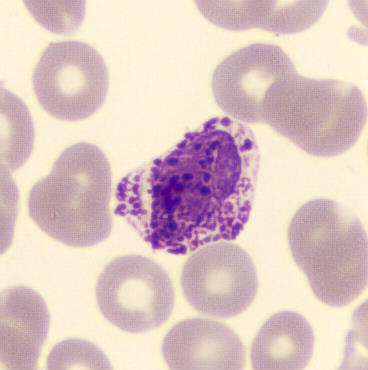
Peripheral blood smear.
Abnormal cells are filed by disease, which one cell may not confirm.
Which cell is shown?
This is a basophil.